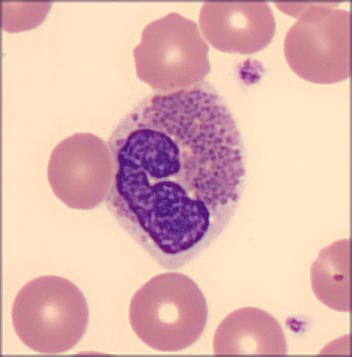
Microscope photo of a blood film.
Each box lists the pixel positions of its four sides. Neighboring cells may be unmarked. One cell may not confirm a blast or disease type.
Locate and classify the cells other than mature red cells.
Eosinophil: left=103, top=81, right=247, bottom=271